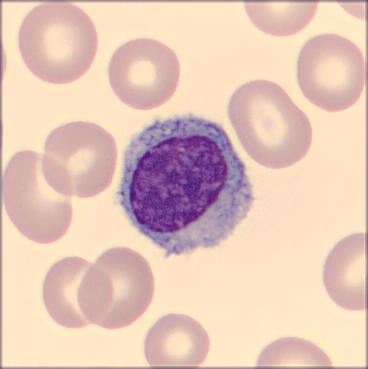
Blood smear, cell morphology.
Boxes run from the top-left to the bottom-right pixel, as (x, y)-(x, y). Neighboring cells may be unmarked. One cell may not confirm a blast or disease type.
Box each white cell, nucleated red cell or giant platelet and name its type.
Large granular lymphocyte: (116, 113)-(254, 259)